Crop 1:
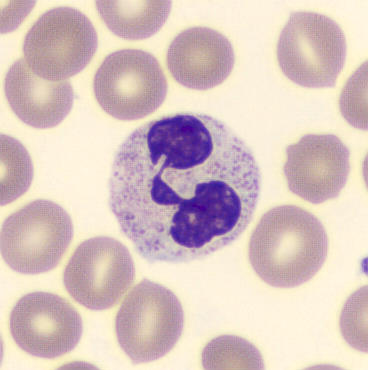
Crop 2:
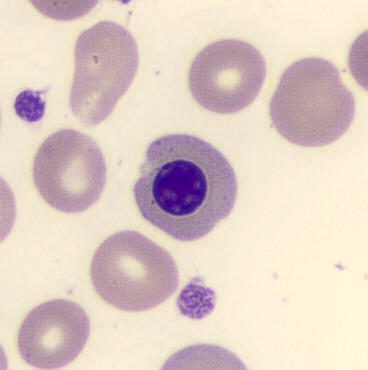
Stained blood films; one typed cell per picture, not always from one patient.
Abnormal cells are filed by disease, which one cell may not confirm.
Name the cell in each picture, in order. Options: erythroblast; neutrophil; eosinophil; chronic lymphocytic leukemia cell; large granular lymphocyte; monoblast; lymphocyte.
Crop 1: neutrophil
Crop 2: erythroblast